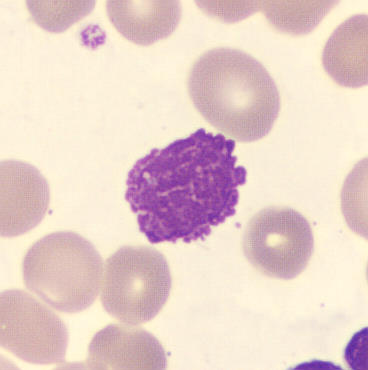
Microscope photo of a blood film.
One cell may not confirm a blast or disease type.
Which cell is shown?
Lysed cell.